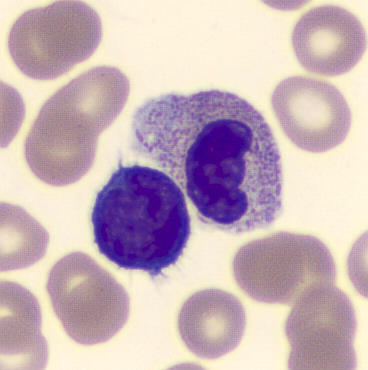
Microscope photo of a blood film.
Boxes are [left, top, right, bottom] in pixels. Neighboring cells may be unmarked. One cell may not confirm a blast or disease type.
Lymphocyte: [89, 163, 191, 274]
Neutrophil: [135, 85, 287, 234]